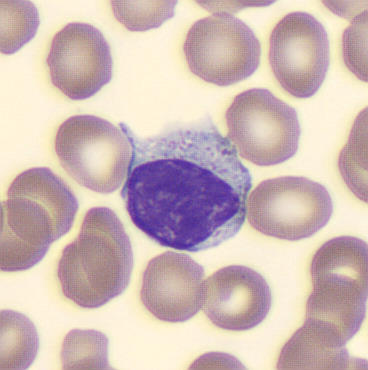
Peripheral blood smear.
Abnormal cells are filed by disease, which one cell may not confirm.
Classified as a large granular lymphocyte.